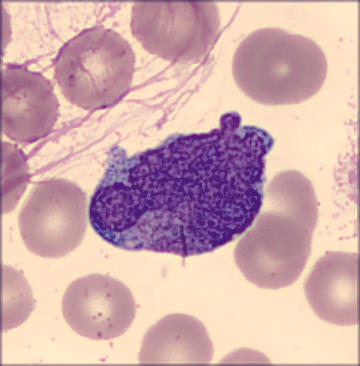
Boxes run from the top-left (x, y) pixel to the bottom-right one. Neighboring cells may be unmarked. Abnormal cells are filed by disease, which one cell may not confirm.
Stained blood film.
(85, 121) to (271, 260): acute promyelocytic leukemia (AML-M3) cell